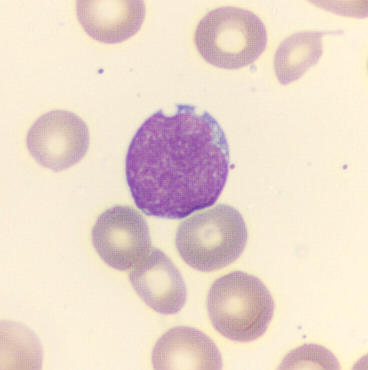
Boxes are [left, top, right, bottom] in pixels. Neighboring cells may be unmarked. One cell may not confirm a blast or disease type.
Microscope photo of a blood film.
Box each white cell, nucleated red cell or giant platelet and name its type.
Lymphoblast: [122, 102, 232, 221]